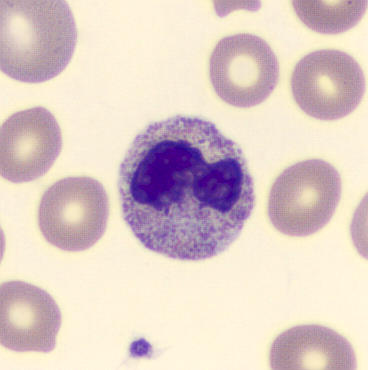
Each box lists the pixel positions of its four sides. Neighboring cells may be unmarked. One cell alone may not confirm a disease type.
Peripheral blood smear.
left=114, top=113, right=259, bottom=264: neutrophil